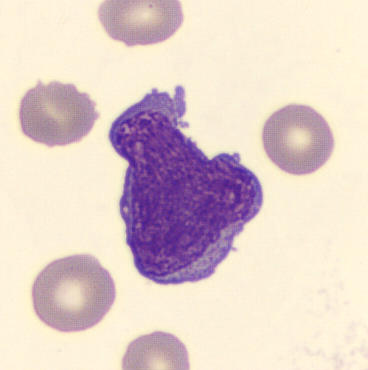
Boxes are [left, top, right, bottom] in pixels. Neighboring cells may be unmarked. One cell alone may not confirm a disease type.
Blood smear, cell morphology.
[110, 86, 263, 289]: acute promyelocytic leukemia (AML-M3) cell